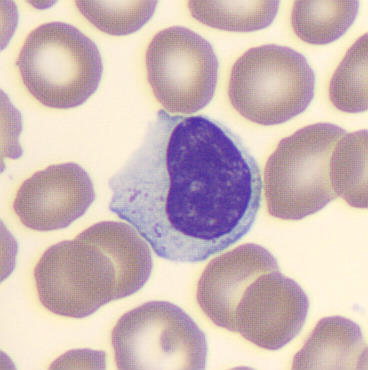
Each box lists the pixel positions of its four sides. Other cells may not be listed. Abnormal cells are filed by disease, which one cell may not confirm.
Peripheral blood smear.
left=108, top=110, right=264, bottom=265: large granular lymphocyte